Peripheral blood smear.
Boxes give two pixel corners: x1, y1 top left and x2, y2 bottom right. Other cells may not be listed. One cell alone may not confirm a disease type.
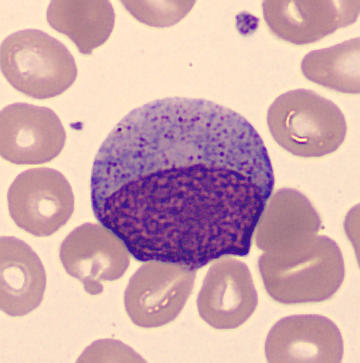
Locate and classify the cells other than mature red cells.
Monocyte: x1=86 y1=94 x2=276 y2=273